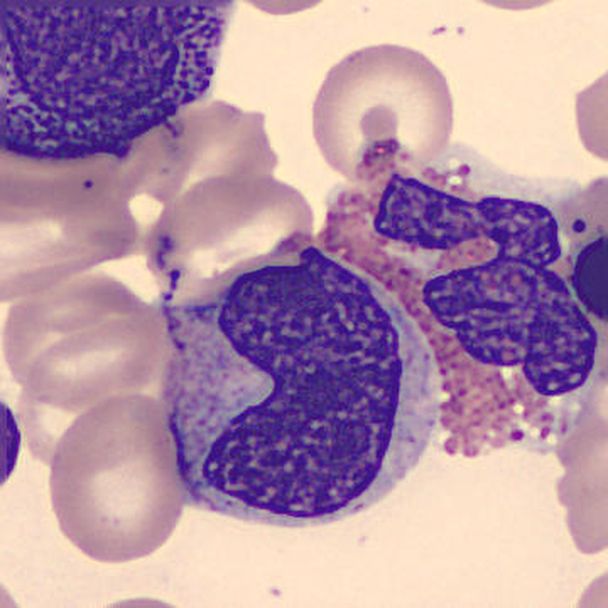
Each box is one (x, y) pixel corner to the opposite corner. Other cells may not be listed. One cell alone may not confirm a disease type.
Microscope photo of a blood film.
(138, 232) to (587, 608): lysed cell